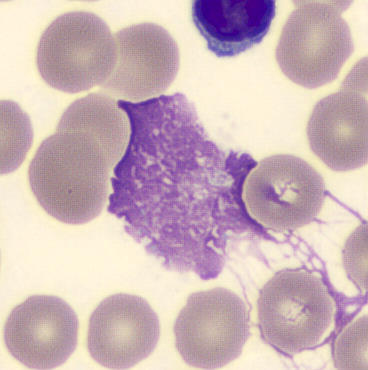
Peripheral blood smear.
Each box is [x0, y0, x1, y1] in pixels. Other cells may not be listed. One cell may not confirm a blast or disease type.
[105, 89, 257, 280]: lysed cell